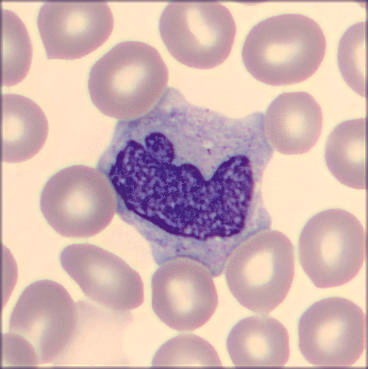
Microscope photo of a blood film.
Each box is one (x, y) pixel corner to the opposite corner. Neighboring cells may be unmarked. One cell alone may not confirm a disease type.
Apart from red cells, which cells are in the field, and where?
Monocyte: (97, 90) to (274, 276)